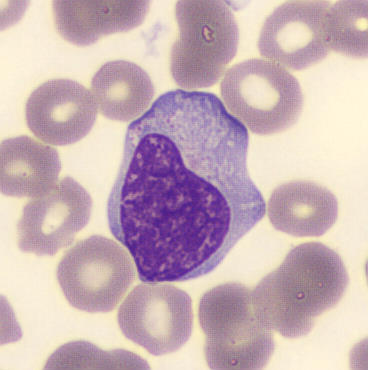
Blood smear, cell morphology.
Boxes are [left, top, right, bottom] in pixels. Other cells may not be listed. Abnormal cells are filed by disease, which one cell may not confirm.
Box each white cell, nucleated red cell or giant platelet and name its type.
Hyperbasophilic/activated lymphocyte: [106, 88, 264, 285]